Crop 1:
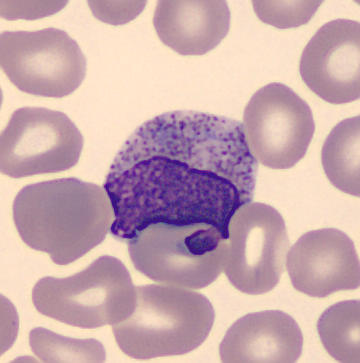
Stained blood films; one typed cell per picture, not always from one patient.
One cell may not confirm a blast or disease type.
Myelocyte.
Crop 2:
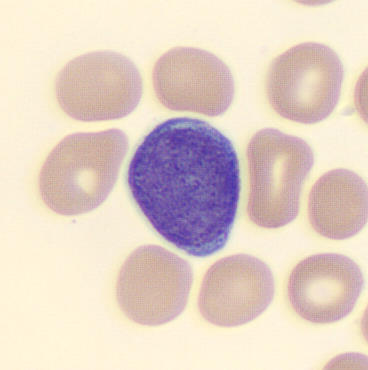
Myeloblast.
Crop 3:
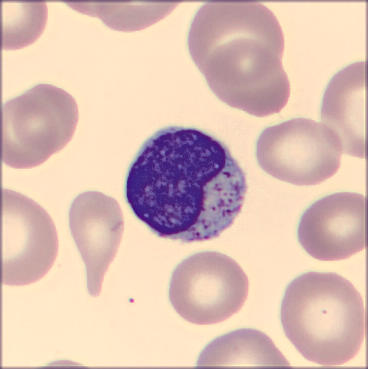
Large granular lymphocyte.
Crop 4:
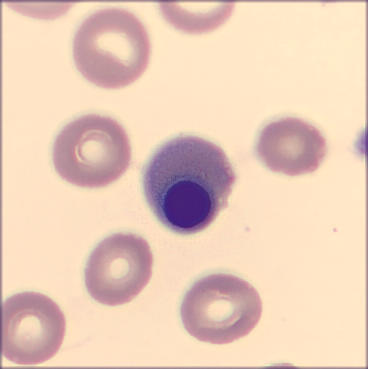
Erythroblast.
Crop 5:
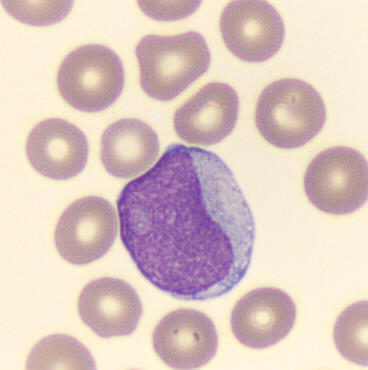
Undifferentiated blast.
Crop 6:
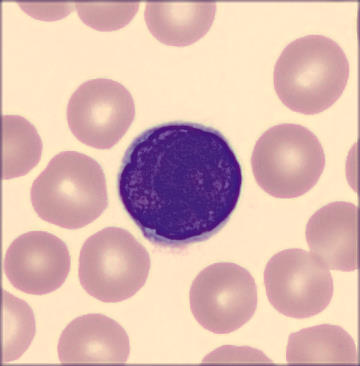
Sézary cell.